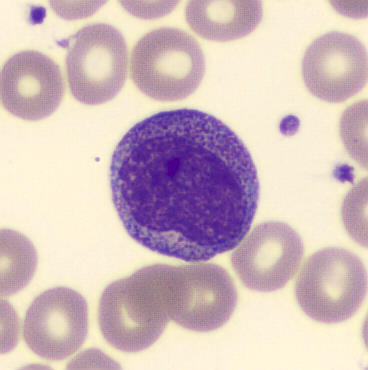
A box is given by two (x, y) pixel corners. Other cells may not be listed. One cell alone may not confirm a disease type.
Peripheral blood smear.
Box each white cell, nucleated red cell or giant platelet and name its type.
Promyelocyte: (105, 104)-(261, 261)